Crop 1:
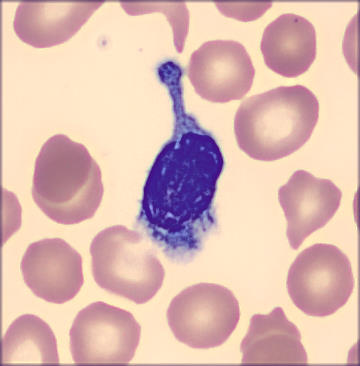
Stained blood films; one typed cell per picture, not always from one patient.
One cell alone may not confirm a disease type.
Lymphocyte.
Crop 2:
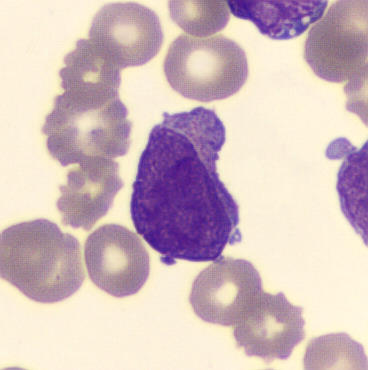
Acute promyelocytic leukemia (AML-M3) cell.
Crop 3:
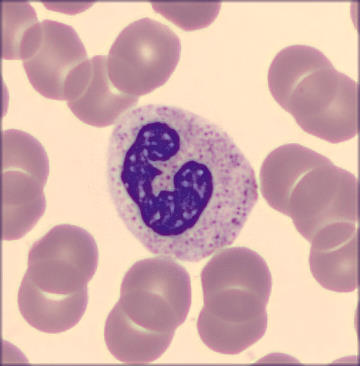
Neutrophil.
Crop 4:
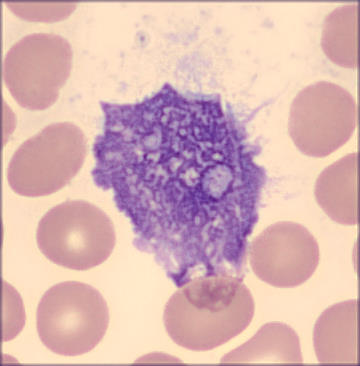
Lysed cell.